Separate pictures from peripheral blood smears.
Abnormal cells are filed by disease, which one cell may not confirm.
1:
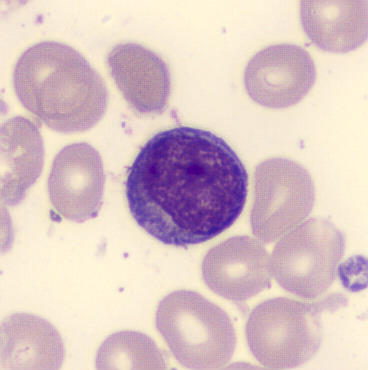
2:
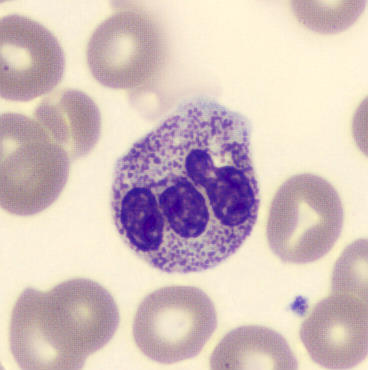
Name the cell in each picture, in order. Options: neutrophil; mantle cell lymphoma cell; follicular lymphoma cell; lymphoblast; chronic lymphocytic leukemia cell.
1: lymphoblast
2: neutrophil